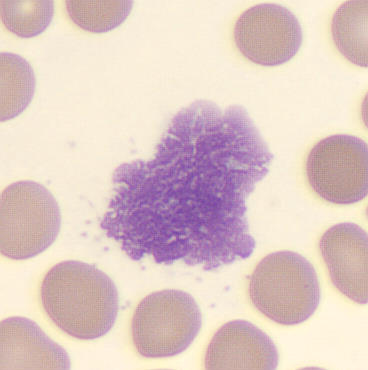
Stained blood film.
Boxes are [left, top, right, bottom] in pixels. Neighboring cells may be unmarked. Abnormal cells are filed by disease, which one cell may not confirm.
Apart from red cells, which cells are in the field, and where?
Lysed cell: [99, 100, 273, 273]